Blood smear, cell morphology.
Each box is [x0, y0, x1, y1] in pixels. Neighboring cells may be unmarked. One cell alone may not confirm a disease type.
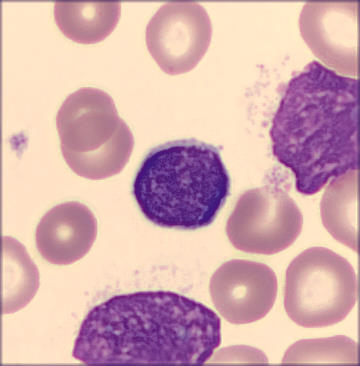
3 cells are marked: lysed cell (2) and chronic lymphocytic leukemia cell (1).
Lysed cell: [60, 289, 231, 366]
Chronic lymphocytic leukemia cell: [131, 135, 230, 232]
Lysed cell: [266, 50, 360, 185]